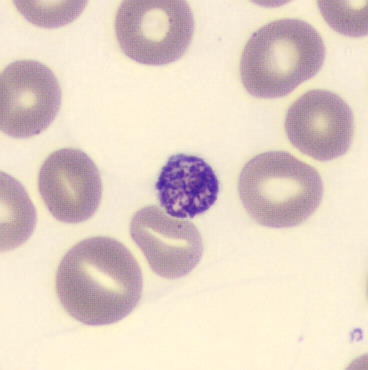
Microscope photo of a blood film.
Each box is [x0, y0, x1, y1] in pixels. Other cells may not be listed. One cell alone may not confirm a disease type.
Giant platelet: [140, 145, 217, 227]